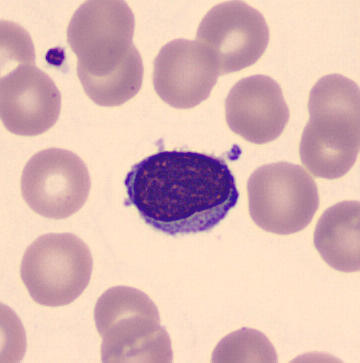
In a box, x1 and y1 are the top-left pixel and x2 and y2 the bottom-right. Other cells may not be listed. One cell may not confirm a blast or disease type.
Blood smear, cell morphology.
x1=124 y1=147 x2=241 y2=236: chronic lymphocytic leukemia cell